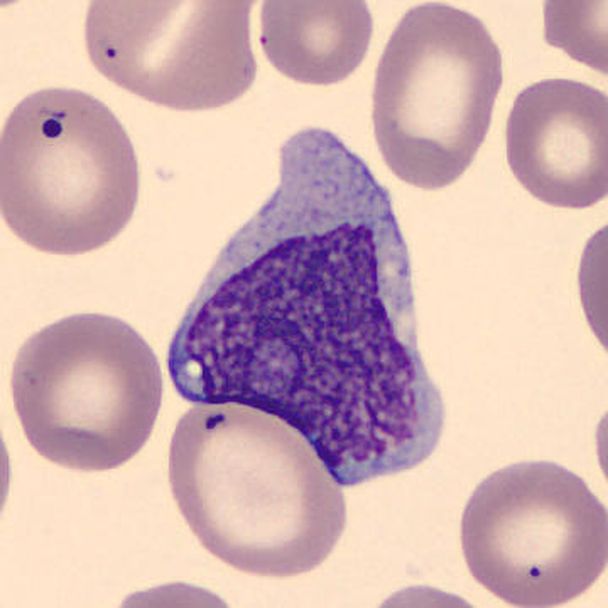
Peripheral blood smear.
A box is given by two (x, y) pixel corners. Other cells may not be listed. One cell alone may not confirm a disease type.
Myeloblast: (162, 129)-(440, 492)